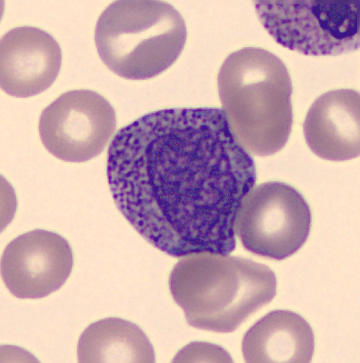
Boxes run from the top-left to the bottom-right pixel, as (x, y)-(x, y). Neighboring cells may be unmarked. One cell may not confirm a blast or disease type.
Stained blood film.
(104, 105)-(256, 258): promyelocyte